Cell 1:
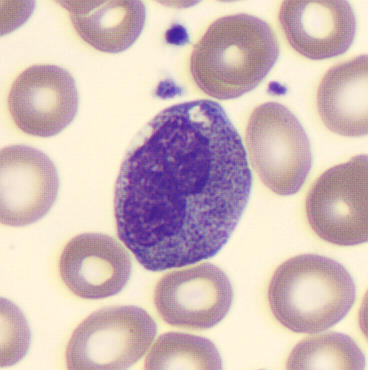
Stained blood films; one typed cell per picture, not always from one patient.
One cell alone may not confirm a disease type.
Metamyelocyte.
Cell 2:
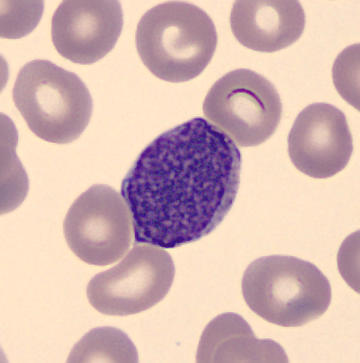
Myelocyte.